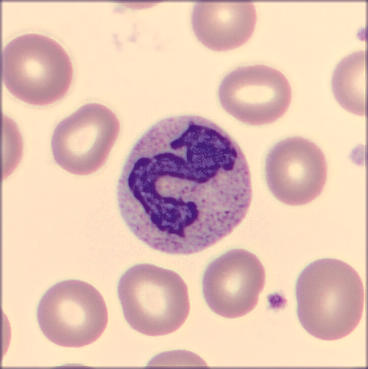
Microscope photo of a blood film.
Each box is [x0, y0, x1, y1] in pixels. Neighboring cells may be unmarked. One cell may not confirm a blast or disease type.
Neutrophil: [114, 114, 254, 257]